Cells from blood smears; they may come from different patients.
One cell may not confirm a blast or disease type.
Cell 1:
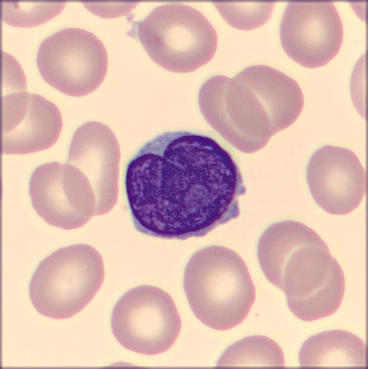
Sézary cell.
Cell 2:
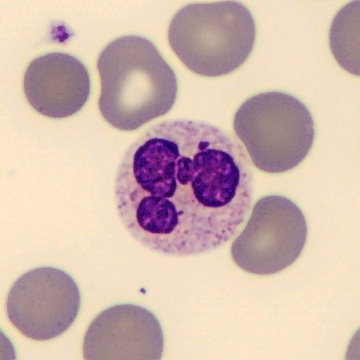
Neutrophil.
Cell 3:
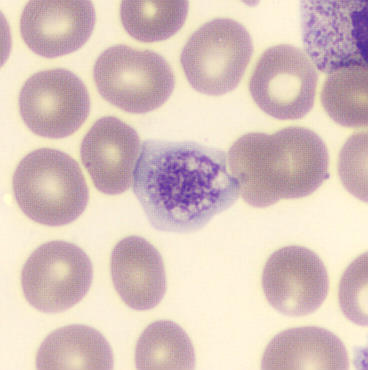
Giant platelet.
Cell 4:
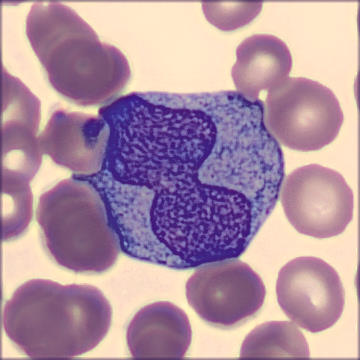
Acute promyelocytic leukemia (AML-M3) cell.